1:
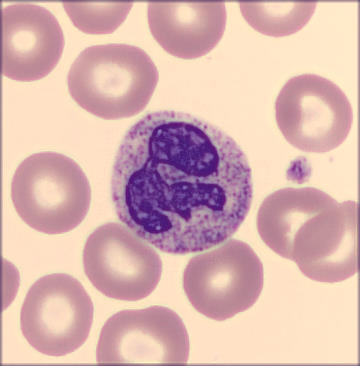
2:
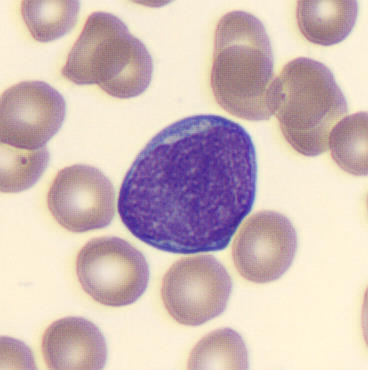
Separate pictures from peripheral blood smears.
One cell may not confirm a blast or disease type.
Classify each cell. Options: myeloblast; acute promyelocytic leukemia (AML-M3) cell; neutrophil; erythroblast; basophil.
1: neutrophil
2: myeloblast